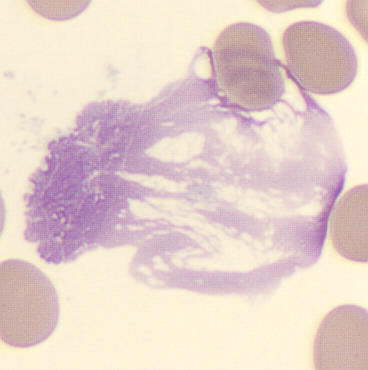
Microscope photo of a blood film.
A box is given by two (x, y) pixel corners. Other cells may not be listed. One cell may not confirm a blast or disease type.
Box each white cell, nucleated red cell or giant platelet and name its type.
Lysed cell: (24, 73)-(345, 301)